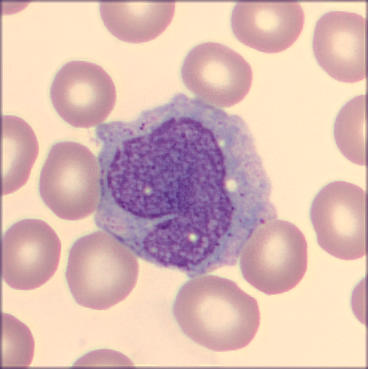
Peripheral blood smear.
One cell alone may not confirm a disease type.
Classified as a monocyte.